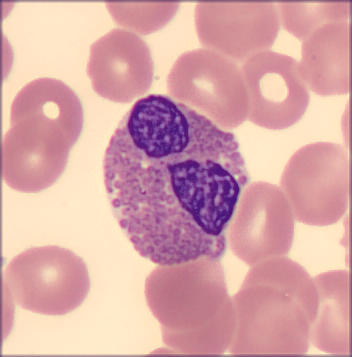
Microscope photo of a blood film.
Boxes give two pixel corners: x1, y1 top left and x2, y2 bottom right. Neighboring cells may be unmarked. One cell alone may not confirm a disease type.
x1=98 y1=95 x2=249 y2=267: eosinophil